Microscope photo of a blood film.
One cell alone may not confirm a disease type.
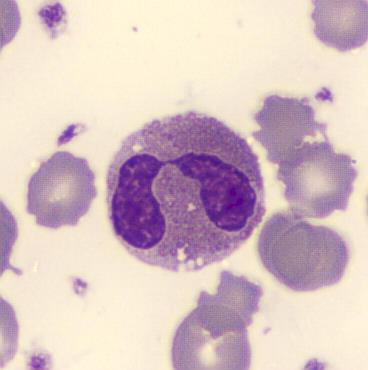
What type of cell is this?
Eosinophil.